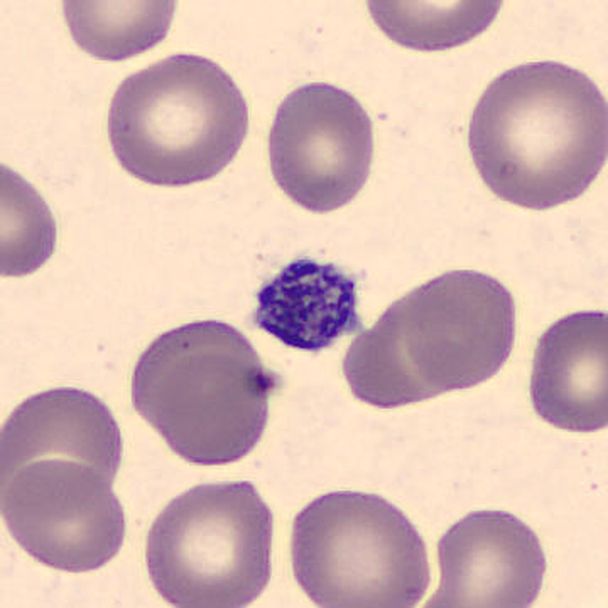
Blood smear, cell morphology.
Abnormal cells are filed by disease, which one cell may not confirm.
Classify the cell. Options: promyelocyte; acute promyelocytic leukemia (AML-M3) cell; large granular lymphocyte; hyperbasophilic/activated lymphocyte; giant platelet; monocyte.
Giant platelet.